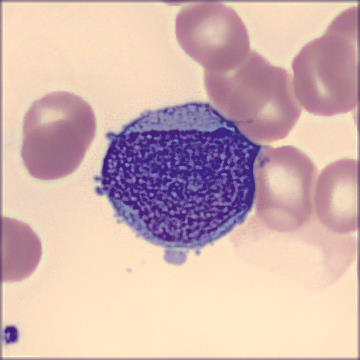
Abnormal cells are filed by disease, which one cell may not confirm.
Blood smear, cell morphology.
Myeloblast.